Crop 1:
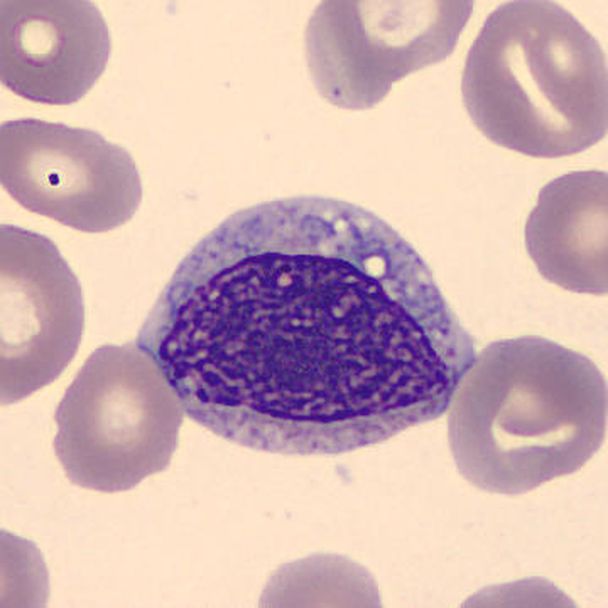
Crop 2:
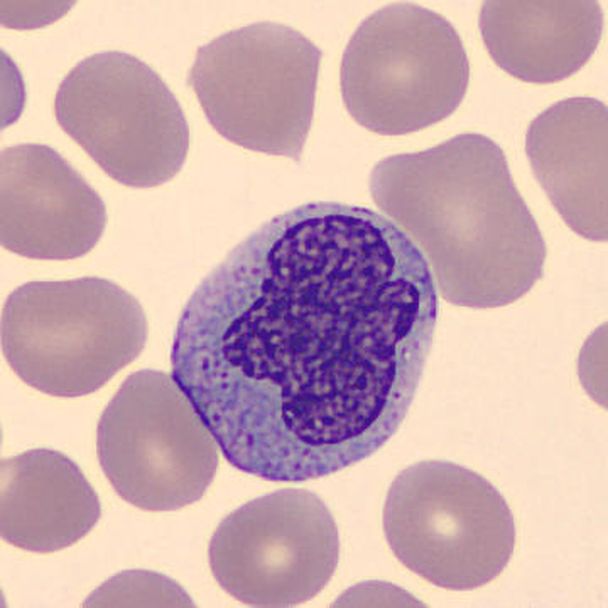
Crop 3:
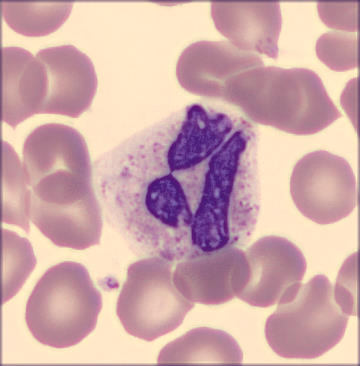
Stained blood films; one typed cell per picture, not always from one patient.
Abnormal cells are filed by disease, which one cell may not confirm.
Crop 1: monocyte
Crop 2: monocyte
Crop 3: neutrophil